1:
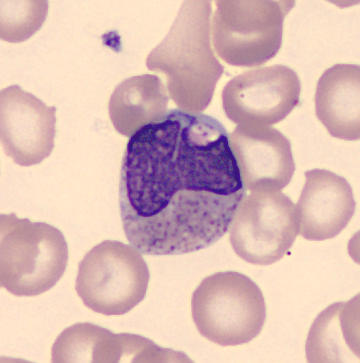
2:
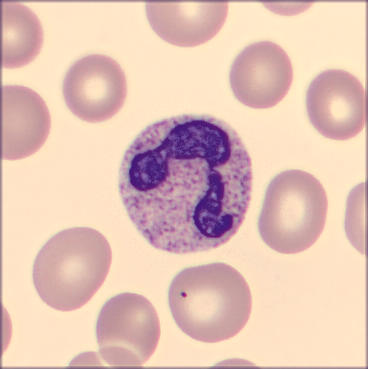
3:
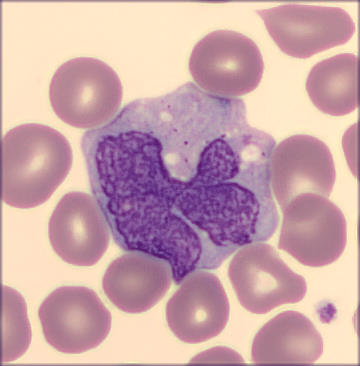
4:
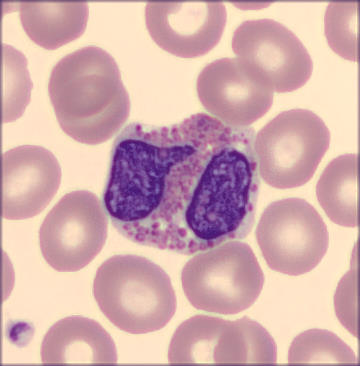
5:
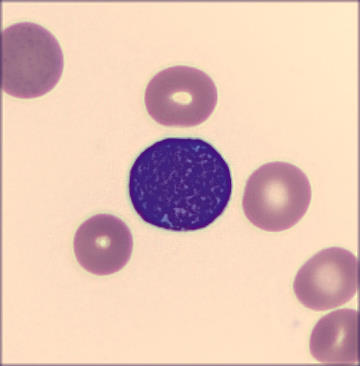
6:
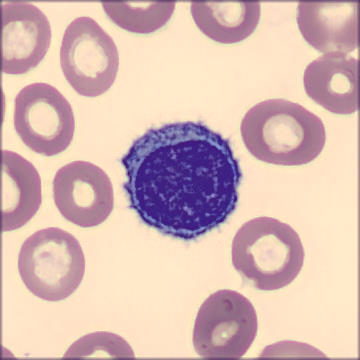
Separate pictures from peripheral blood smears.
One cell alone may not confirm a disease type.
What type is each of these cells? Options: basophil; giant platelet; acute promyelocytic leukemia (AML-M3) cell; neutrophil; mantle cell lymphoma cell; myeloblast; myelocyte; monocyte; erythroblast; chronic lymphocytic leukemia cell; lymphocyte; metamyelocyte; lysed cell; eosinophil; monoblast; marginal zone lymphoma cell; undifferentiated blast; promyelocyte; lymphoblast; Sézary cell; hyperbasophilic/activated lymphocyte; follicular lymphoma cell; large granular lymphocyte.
1: metamyelocyte
2: neutrophil
3: monocyte
4: eosinophil
5: lymphoblast
6: lymphocyte